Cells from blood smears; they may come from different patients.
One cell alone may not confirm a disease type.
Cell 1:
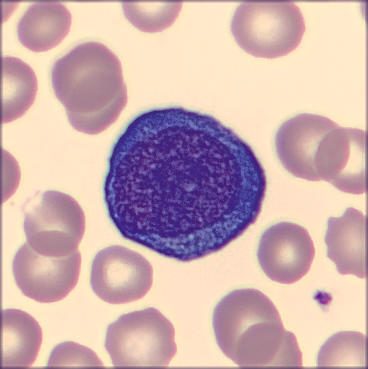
Hyperbasophilic/activated lymphocyte.
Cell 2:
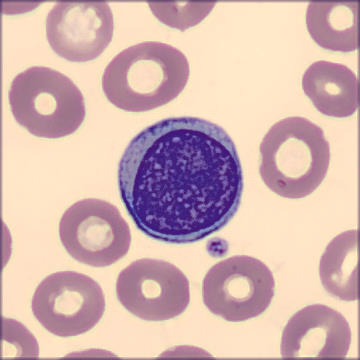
Mantle cell lymphoma cell.
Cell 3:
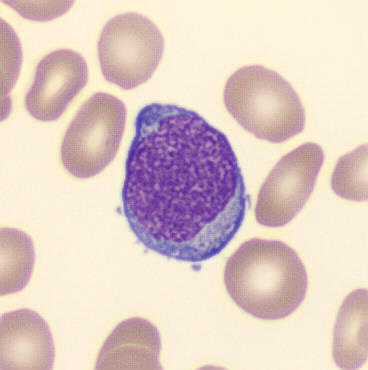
Myeloblast.
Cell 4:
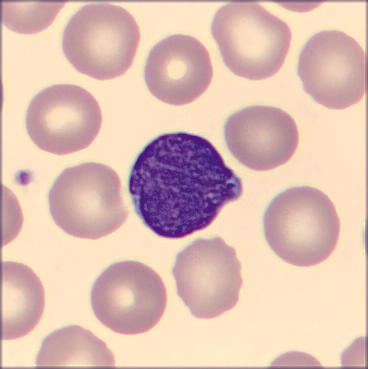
Follicular lymphoma cell.
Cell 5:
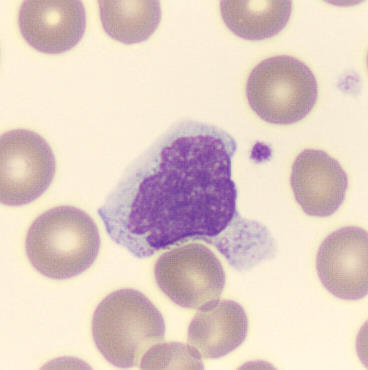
Large granular lymphocyte.
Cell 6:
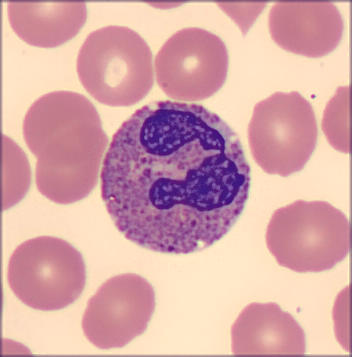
Eosinophil.
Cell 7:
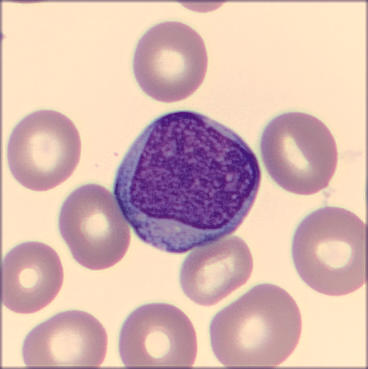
Myeloblast.
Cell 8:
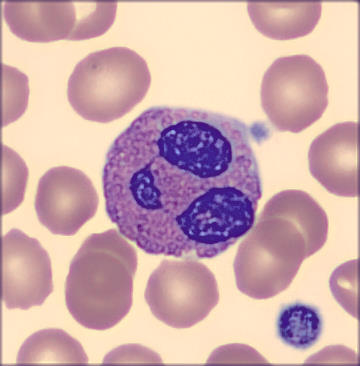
Eosinophil.